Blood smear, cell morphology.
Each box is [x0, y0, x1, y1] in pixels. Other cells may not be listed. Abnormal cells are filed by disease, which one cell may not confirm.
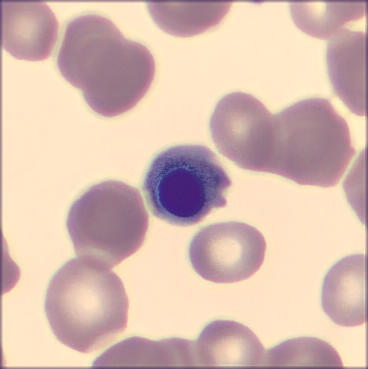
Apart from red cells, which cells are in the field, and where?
Erythroblast: [140, 143, 231, 226]